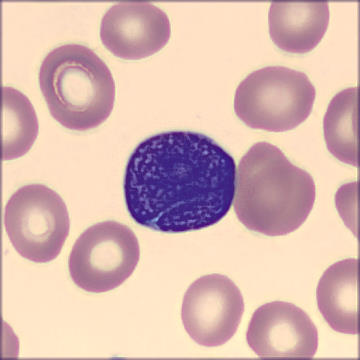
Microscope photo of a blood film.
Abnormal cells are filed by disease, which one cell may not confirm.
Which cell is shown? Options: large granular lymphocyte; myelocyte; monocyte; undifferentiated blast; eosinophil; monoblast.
This is an undifferentiated blast.